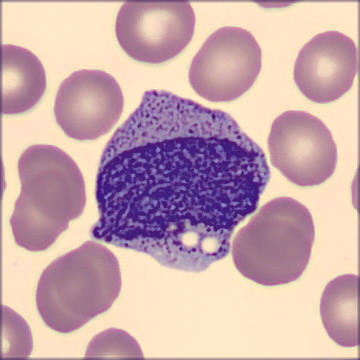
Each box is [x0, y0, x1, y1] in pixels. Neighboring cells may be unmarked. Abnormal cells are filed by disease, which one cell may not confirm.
Blood smear, cell morphology.
Acute promyelocytic leukemia (AML-M3) cell: [90, 88, 271, 273]